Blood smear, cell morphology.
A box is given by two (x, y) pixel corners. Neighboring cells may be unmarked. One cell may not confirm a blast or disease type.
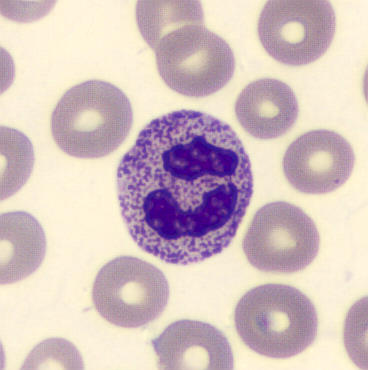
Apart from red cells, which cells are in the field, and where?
Neutrophil: (113, 107)-(257, 268)